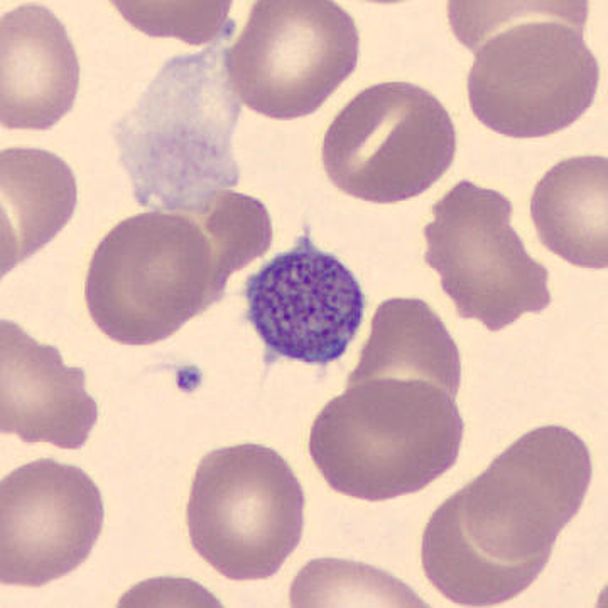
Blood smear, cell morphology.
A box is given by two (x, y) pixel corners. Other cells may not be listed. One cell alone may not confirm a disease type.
(245, 238)-(366, 366): giant platelet